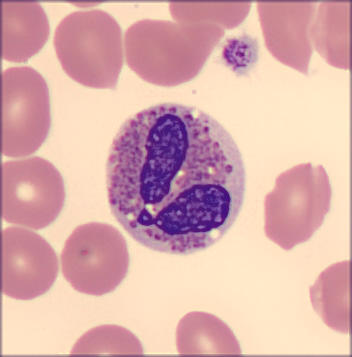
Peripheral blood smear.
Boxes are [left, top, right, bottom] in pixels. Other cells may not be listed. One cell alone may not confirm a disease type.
[104, 100, 245, 255]: eosinophil